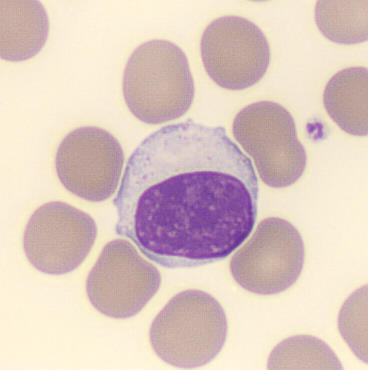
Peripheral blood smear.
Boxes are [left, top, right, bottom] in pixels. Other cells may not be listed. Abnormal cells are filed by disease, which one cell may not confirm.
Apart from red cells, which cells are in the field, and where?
Large granular lymphocyte: [115, 117, 259, 272]